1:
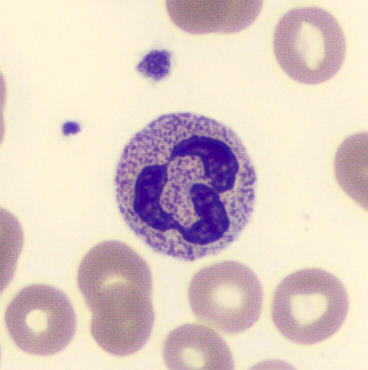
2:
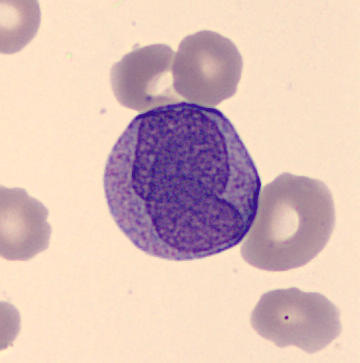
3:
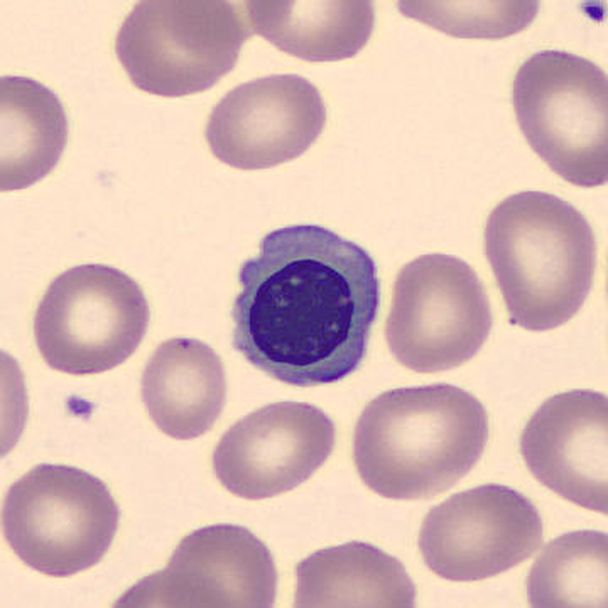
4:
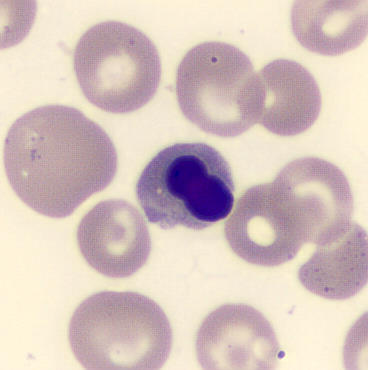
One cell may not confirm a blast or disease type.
Separate pictures from peripheral blood smears.
1: neutrophil
2: acute promyelocytic leukemia (AML-M3) cell
3: erythroblast
4: erythroblast